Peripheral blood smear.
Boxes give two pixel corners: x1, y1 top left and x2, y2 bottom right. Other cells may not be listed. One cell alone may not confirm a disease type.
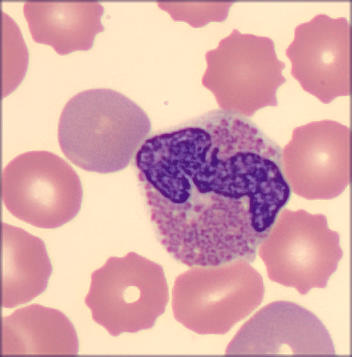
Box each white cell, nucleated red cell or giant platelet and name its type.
Eosinophil: x1=134 y1=108 x2=291 y2=269